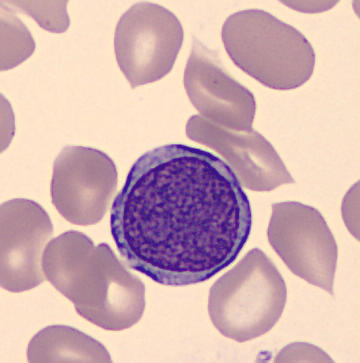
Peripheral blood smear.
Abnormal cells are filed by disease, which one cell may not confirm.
The cell is an undifferentiated blast.